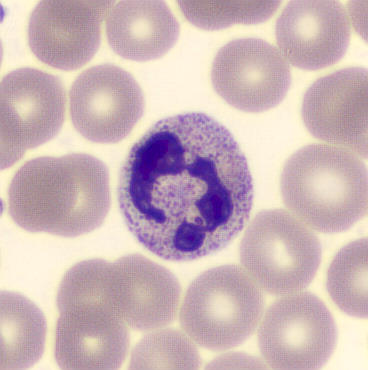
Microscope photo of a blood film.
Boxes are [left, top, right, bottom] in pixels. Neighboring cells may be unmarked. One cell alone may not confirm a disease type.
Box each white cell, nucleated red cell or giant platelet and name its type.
Neutrophil: [116, 109, 257, 263]